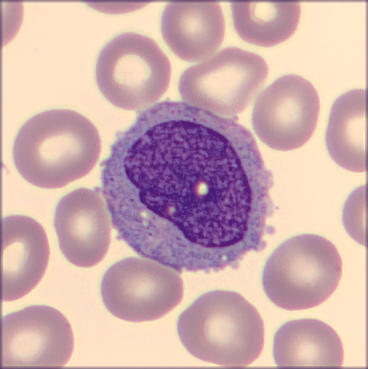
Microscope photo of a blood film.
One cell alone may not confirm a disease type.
This is a monocyte.